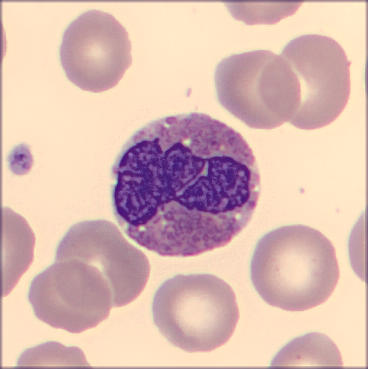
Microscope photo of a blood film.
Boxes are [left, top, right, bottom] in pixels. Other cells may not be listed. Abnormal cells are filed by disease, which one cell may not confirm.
[108, 111, 262, 260]: eosinophil